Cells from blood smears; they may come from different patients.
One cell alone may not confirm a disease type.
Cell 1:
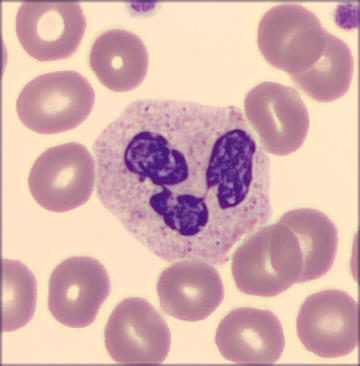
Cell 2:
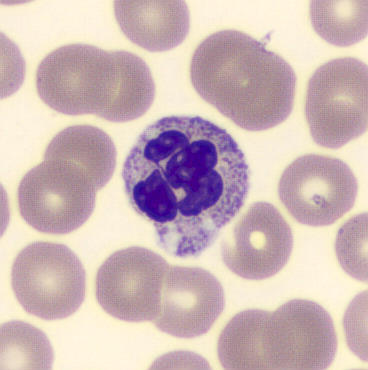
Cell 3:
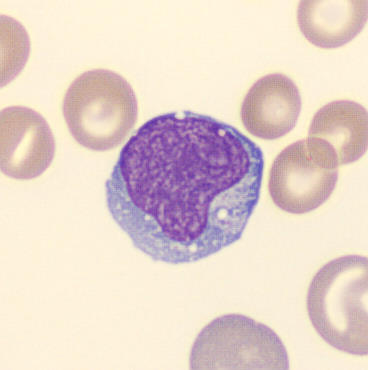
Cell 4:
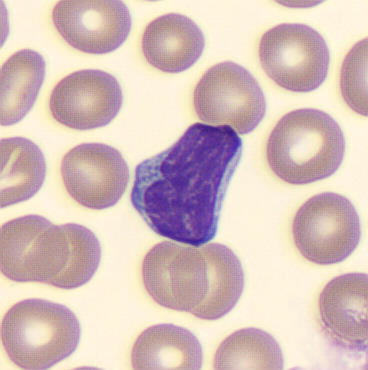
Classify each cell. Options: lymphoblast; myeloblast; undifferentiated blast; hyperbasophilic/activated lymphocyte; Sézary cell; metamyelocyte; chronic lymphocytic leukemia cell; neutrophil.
Cell 1: neutrophil
Cell 2: neutrophil
Cell 3: hyperbasophilic/activated lymphocyte
Cell 4: chronic lymphocytic leukemia cell